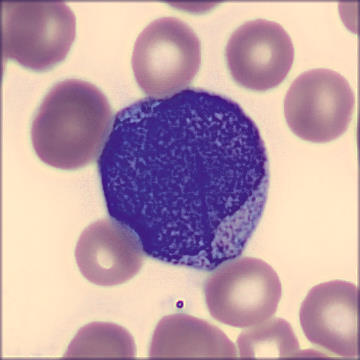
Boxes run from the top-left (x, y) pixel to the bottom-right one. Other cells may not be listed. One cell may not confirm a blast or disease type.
Peripheral blood smear.
Acute promyelocytic leukemia (AML-M3) cell: (95, 84) to (272, 272)